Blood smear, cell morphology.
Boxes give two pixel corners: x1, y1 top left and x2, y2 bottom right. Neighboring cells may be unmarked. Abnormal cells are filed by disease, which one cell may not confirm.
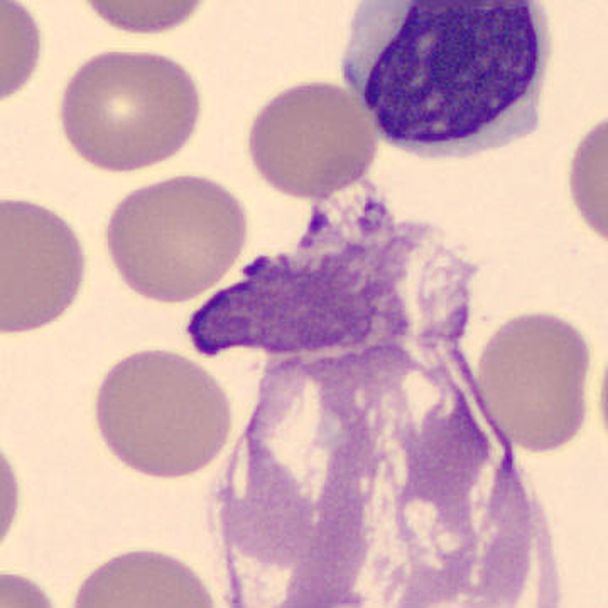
Lysed cell: x1=192 y1=175 x2=512 y2=608